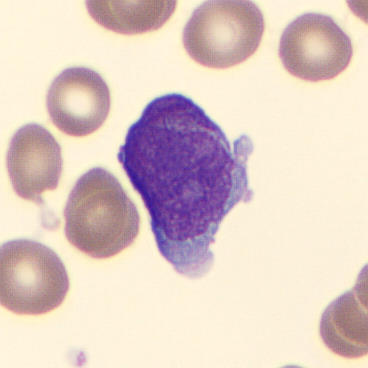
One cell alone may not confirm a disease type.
Blood smear, cell morphology.
Cell type: acute promyelocytic leukemia (AML-M3) cell.